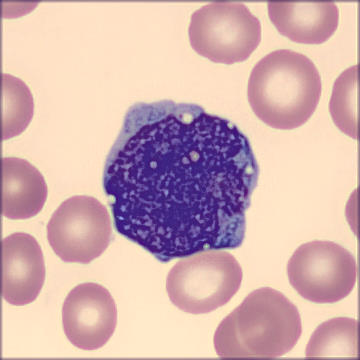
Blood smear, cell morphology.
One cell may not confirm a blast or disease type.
Undifferentiated blast.